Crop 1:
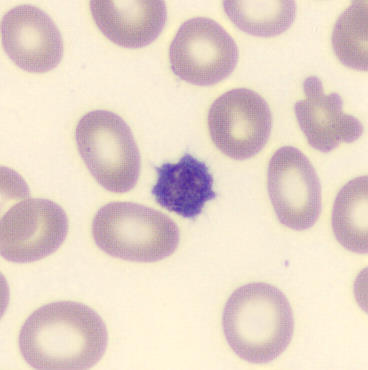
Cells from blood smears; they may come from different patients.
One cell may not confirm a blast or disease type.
Giant platelet.
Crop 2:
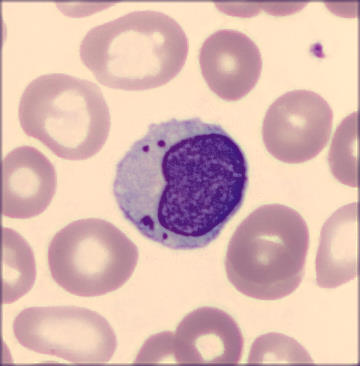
Large granular lymphocyte.